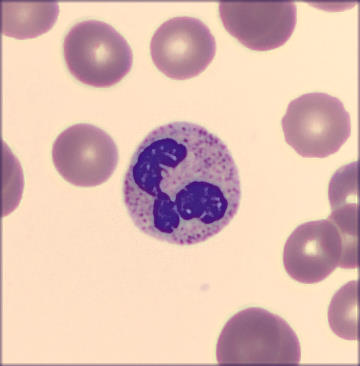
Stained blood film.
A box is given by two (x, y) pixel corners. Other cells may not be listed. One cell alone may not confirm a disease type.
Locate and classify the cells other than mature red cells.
Neutrophil: (122, 119)-(241, 247)